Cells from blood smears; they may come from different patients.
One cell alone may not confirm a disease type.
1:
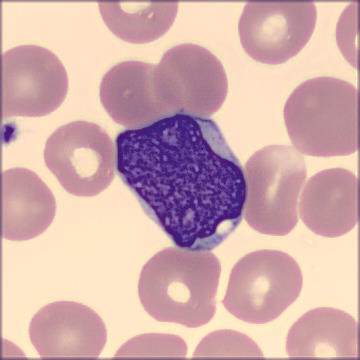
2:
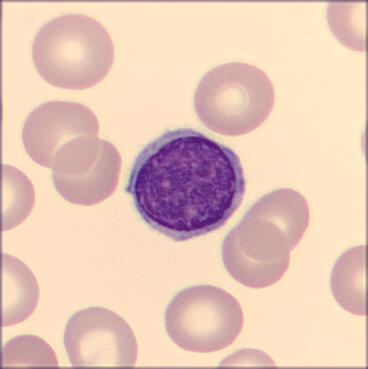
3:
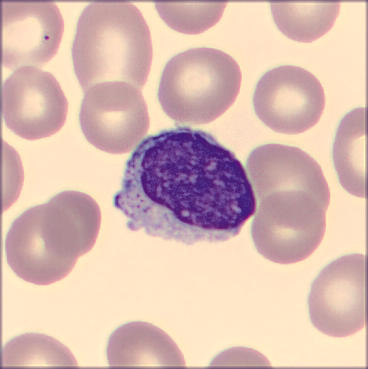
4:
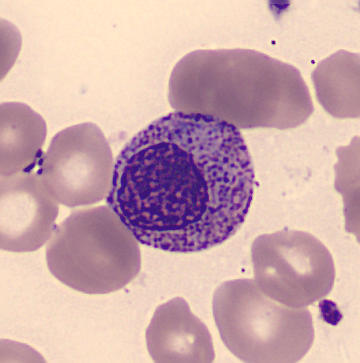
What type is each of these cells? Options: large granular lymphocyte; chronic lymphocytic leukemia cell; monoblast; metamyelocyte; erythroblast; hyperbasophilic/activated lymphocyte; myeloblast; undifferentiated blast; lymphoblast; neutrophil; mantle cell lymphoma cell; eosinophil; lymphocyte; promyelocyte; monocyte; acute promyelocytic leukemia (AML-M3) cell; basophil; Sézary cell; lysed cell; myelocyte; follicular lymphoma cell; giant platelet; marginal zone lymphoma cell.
1: undifferentiated blast
2: marginal zone lymphoma cell
3: large granular lymphocyte
4: myelocyte